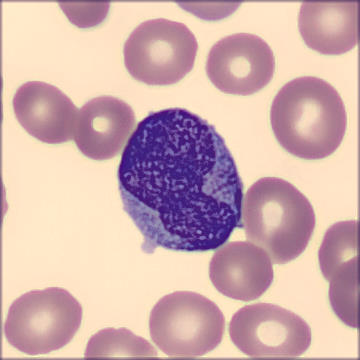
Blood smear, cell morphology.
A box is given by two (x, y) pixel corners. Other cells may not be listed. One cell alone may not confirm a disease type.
Acute promyelocytic leukemia (AML-M3) cell: (116, 105)-(246, 252)